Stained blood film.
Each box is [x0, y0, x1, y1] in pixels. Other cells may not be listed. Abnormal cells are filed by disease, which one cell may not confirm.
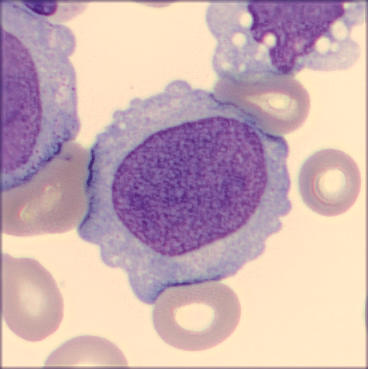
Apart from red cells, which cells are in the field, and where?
Monoblast: [0, 7, 55, 186]
Monoblast: [79, 83, 289, 308]
Monoblast: [219, 0, 345, 74]
3 cells are marked: monoblast (3).